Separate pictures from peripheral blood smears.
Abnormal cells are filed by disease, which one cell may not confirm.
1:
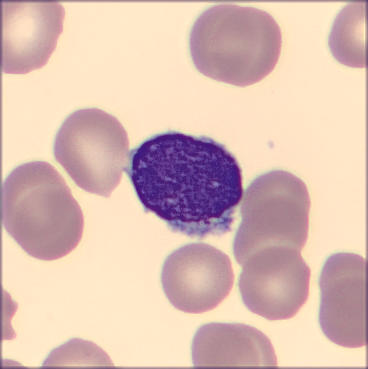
Lymphocyte.
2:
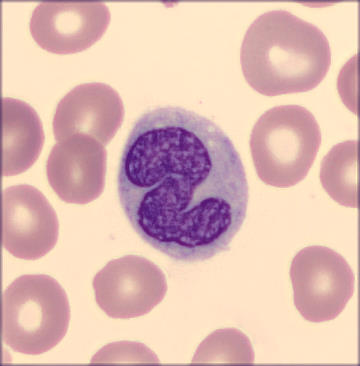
Monocyte.
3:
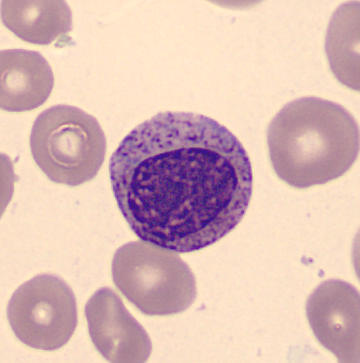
Myelocyte.